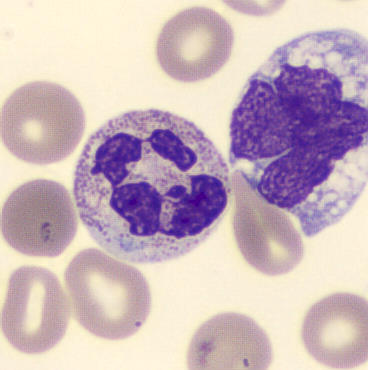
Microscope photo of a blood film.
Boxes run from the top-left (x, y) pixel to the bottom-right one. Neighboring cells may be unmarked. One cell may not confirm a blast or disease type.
Neutrophil: (71, 105) to (232, 265)
Monocyte: (225, 24) to (368, 242)